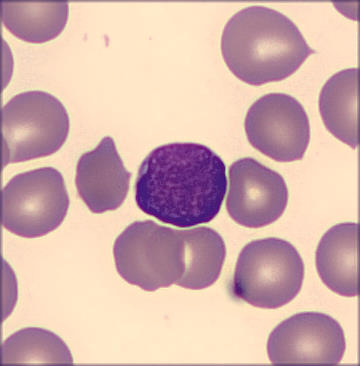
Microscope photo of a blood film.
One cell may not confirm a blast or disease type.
Follicular lymphoma cell.